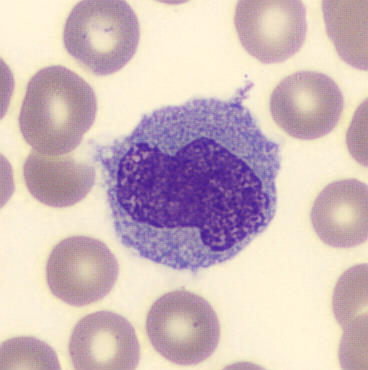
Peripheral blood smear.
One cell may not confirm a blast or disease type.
Monocyte.